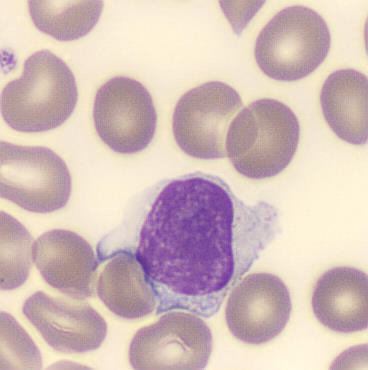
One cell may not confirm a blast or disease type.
Microscope photo of a blood film.
Large granular lymphocyte.